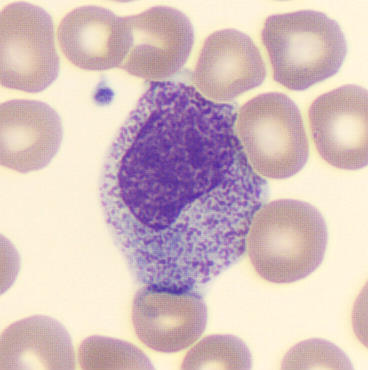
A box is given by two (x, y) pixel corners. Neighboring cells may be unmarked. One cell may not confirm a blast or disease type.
Blood smear, cell morphology.
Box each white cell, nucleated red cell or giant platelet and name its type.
Metamyelocyte: (95, 77)-(266, 303)